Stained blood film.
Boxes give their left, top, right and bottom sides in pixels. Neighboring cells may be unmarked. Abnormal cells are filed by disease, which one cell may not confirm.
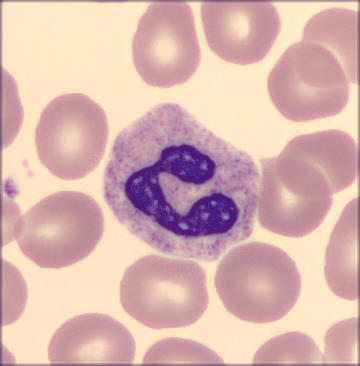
left=102, top=101, right=256, bottom=262: neutrophil